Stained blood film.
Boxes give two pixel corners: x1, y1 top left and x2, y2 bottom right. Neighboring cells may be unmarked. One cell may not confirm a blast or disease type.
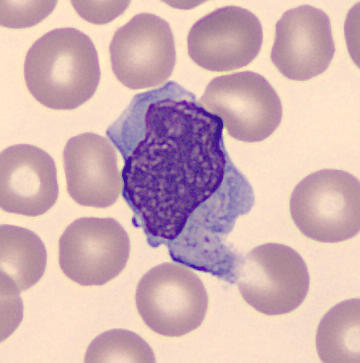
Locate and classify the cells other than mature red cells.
Hyperbasophilic/activated lymphocyte: x1=107 y1=79 x2=252 y2=277